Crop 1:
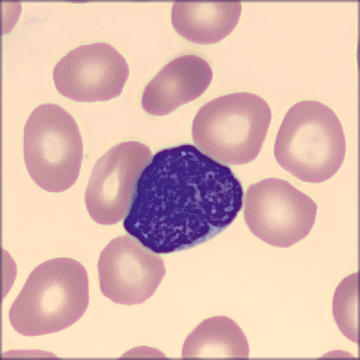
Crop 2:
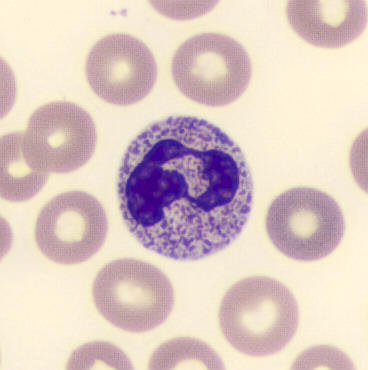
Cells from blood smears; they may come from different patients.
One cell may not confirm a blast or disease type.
Crop 1: undifferentiated blast
Crop 2: neutrophil